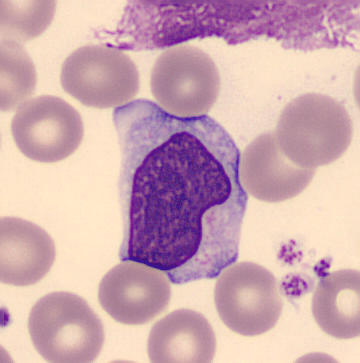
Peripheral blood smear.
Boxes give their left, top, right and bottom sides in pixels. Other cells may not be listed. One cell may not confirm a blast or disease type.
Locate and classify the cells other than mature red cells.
Hyperbasophilic/activated lymphocyte: left=113, top=97, right=248, bottom=286